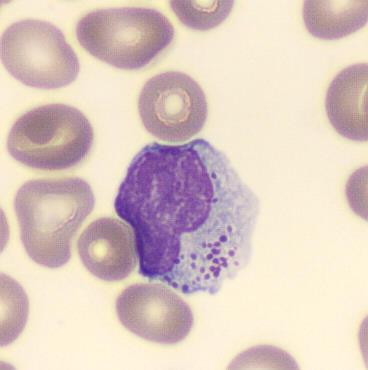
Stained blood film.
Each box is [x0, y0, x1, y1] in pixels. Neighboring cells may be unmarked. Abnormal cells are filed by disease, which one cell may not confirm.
Large granular lymphocyte: [111, 135, 261, 298]